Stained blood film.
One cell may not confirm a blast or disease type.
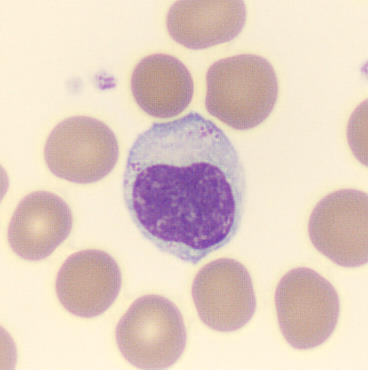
The cell is a large granular lymphocyte.